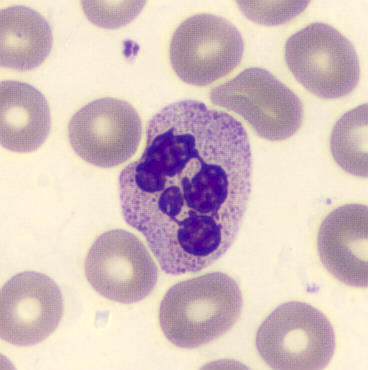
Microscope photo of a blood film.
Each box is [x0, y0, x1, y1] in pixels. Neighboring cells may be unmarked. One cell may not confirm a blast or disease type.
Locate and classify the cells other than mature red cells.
Neutrophil: [115, 99, 258, 277]